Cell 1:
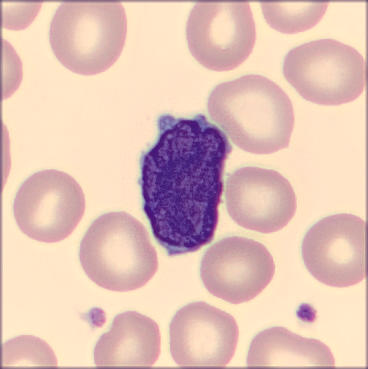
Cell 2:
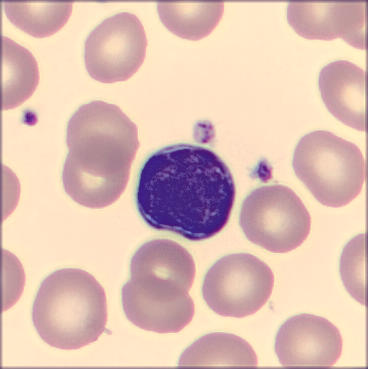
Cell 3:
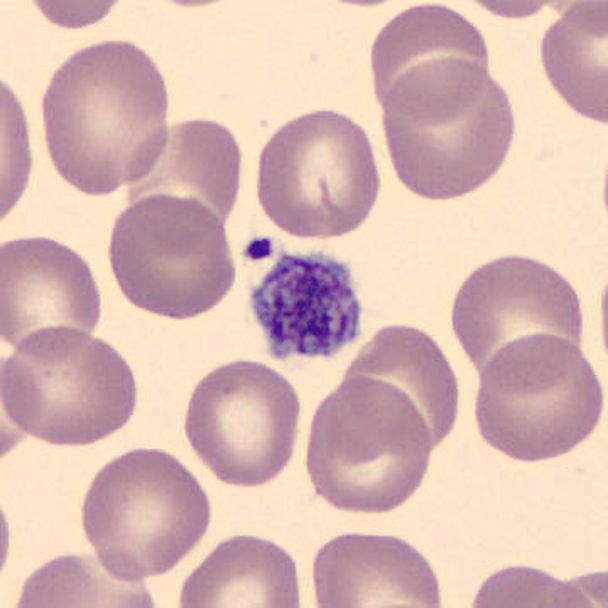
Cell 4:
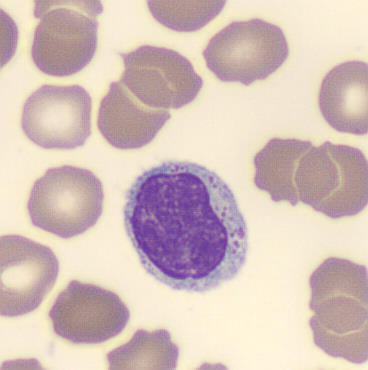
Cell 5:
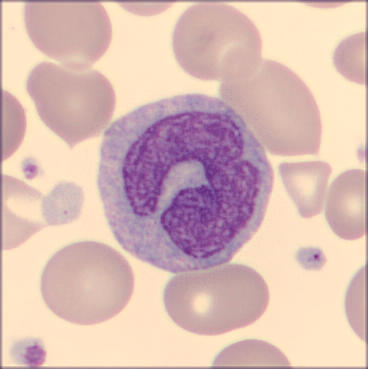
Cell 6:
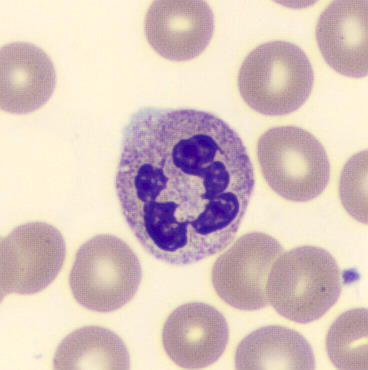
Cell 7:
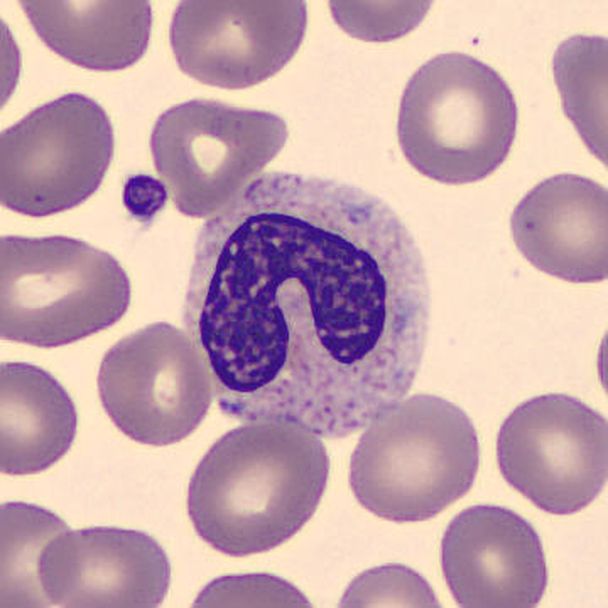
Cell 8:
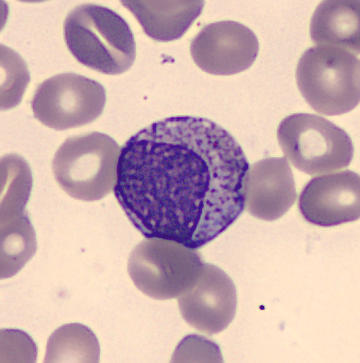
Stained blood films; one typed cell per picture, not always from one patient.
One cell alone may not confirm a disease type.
Cell 1: Sézary cell
Cell 2: chronic lymphocytic leukemia cell
Cell 3: giant platelet
Cell 4: large granular lymphocyte
Cell 5: monocyte
Cell 6: neutrophil
Cell 7: metamyelocyte
Cell 8: myelocyte